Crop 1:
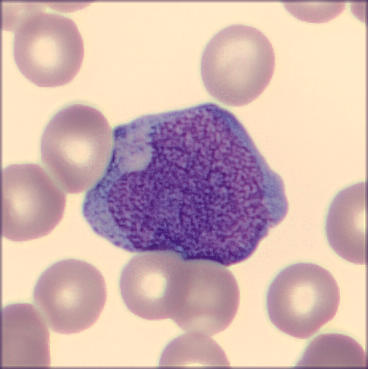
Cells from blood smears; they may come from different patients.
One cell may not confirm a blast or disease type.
Myeloblast.
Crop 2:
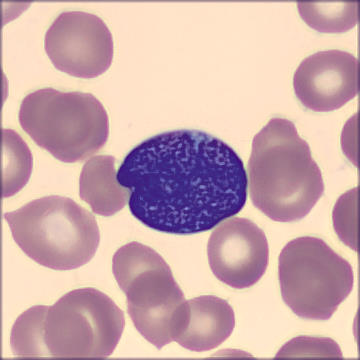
Undifferentiated blast.
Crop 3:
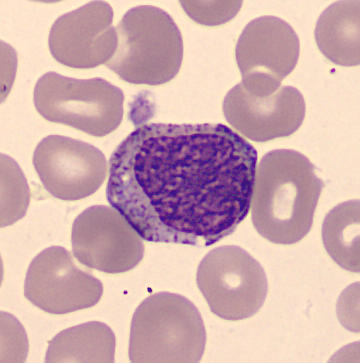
Myelocyte.